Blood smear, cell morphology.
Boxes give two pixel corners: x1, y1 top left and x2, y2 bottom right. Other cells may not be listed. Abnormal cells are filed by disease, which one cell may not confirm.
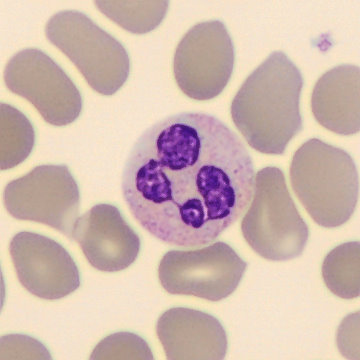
x1=119 y1=110 x2=257 y2=250: neutrophil